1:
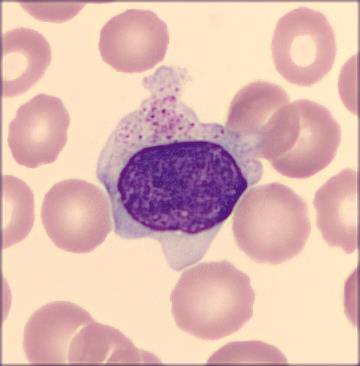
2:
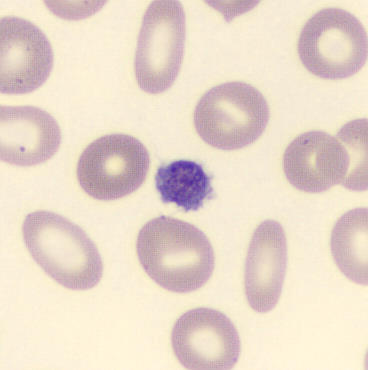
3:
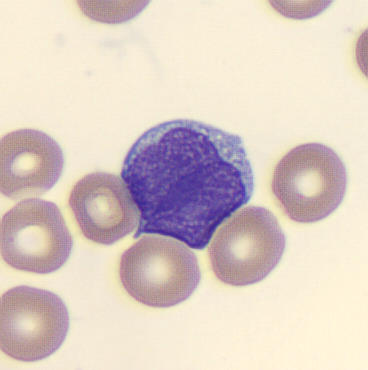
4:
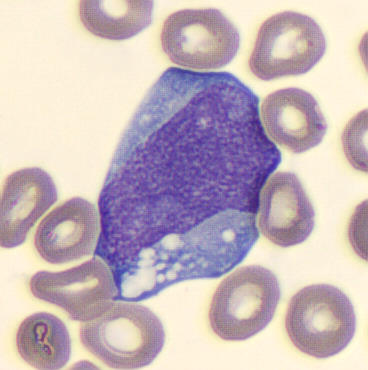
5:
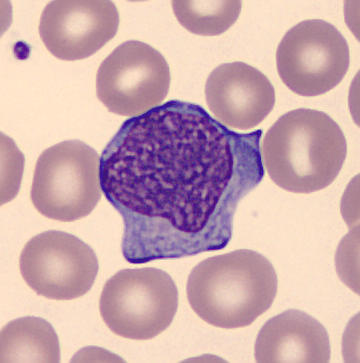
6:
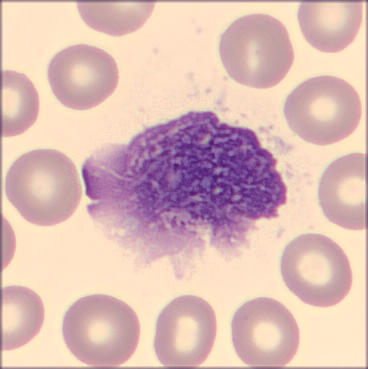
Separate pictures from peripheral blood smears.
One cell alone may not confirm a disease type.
1: large granular lymphocyte
2: giant platelet
3: myeloblast
4: monoblast
5: hyperbasophilic/activated lymphocyte
6: lysed cell